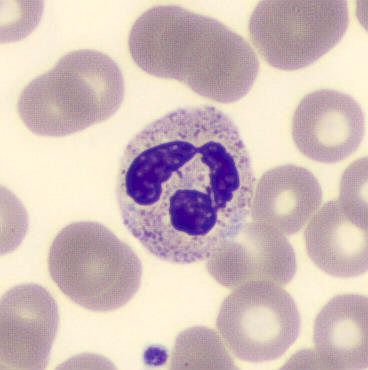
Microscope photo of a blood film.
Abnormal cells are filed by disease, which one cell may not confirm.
Classified as a neutrophil.